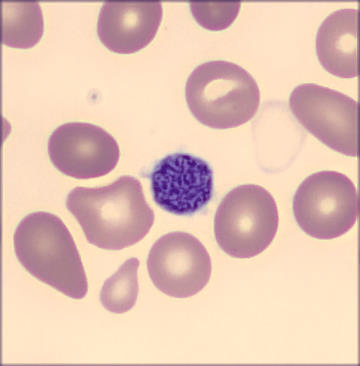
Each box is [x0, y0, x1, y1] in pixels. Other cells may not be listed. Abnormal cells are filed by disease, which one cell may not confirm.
Blood smear, cell morphology.
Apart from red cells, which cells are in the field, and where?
Giant platelet: [149, 151, 214, 217]